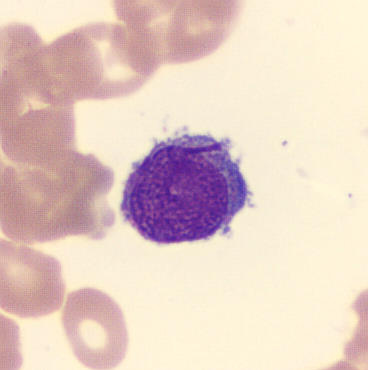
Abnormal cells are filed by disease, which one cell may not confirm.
Microscope photo of a blood film.
Classified as an acute promyelocytic leukemia (AML-M3) cell.